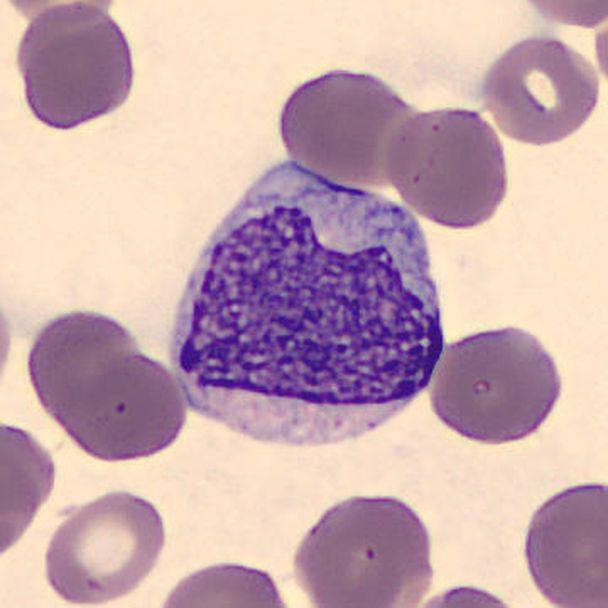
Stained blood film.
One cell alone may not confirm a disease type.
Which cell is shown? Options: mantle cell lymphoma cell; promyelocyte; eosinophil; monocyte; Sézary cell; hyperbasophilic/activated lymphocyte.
Monocyte.